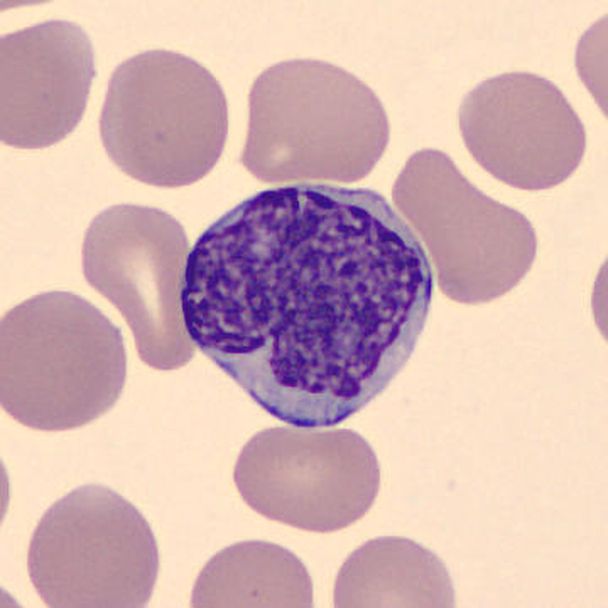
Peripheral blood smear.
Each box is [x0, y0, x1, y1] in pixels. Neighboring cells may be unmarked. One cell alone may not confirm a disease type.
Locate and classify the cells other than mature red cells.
Lymphocyte: [178, 177, 438, 428]